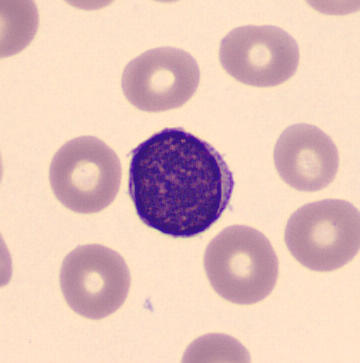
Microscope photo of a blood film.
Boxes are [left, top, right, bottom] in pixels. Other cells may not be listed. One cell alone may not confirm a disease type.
[125, 125, 235, 239]: lymphocyte